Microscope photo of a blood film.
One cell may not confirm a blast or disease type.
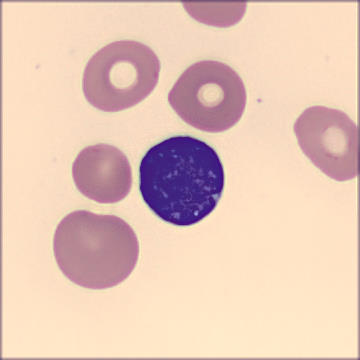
Cell type: lymphoblast.